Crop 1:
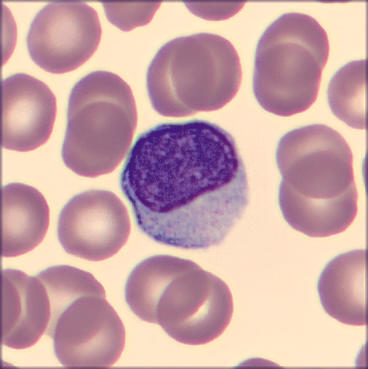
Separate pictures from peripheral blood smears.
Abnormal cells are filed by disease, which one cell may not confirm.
Lymphocyte.
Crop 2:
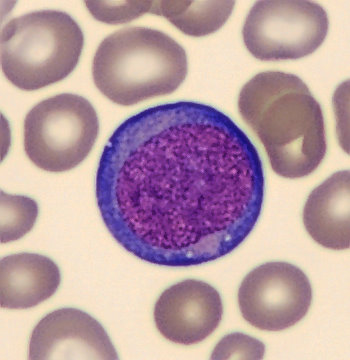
Undifferentiated blast.